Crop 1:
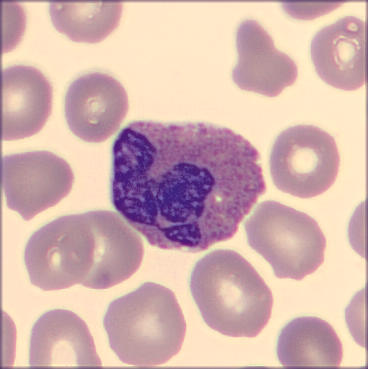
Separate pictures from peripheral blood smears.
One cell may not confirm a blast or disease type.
Eosinophil.
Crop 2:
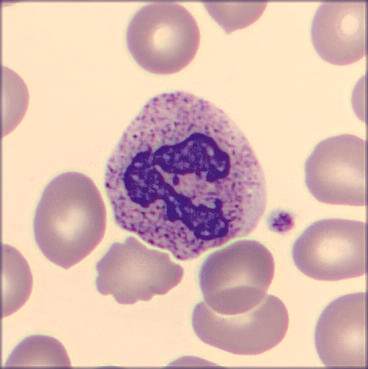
Neutrophil.
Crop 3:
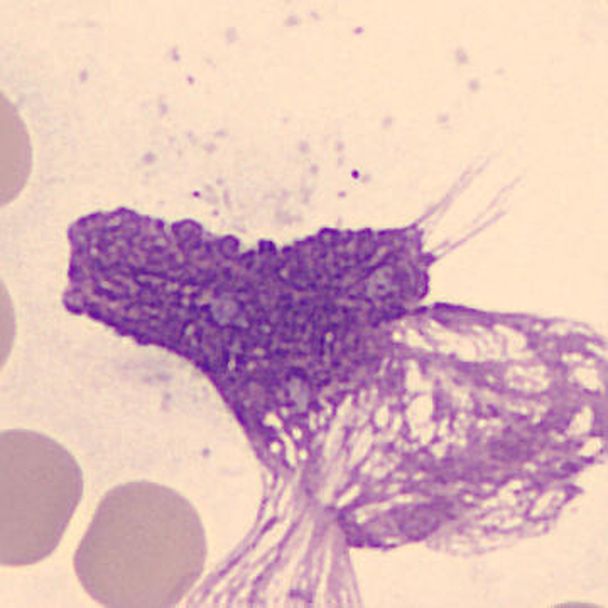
Lysed cell.
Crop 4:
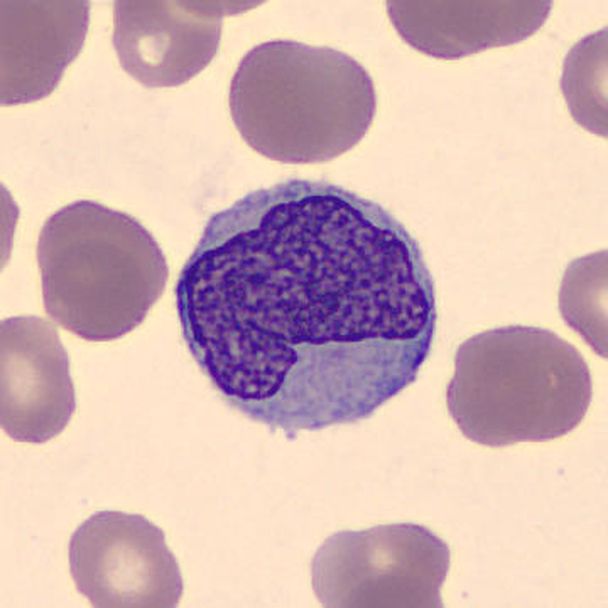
Monocyte.